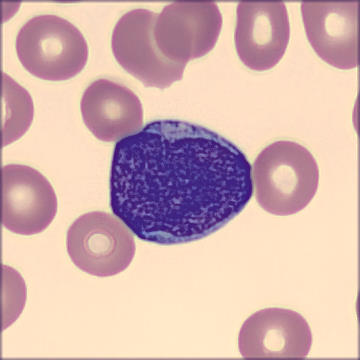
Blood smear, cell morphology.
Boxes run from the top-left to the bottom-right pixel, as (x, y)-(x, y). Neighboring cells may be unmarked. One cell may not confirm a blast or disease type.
Myeloblast: (107, 116)-(254, 247)